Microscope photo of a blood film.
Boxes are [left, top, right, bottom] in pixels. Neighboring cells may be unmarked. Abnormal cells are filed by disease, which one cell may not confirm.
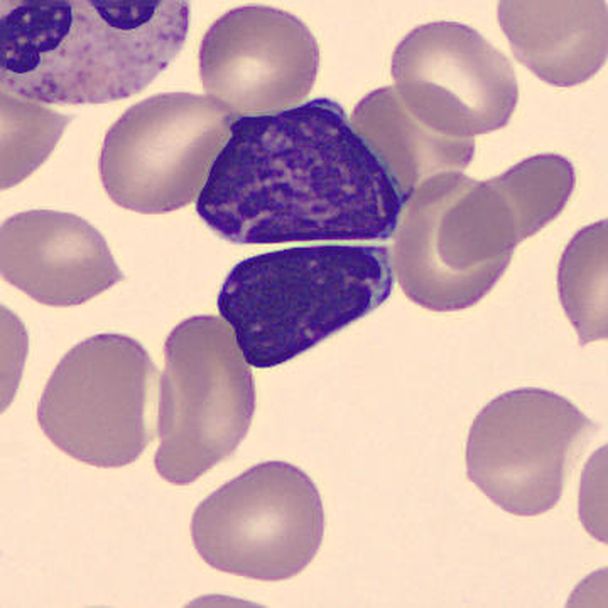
[214, 241, 399, 367]: chronic lymphocytic leukemia cell